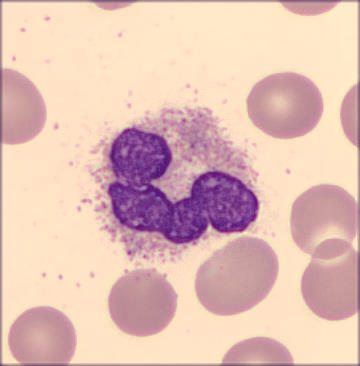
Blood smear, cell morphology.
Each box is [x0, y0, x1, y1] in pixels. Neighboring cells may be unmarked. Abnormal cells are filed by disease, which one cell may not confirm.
Lysed cell: [92, 101, 260, 270]